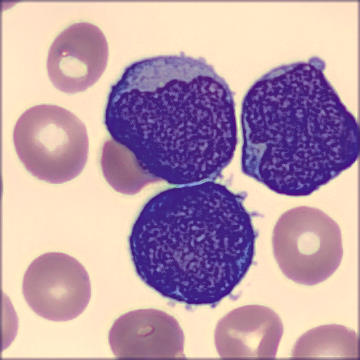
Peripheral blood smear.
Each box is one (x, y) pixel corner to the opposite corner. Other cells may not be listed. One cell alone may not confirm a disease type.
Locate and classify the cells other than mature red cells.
Undifferentiated blast: (100, 50) to (239, 191)
Undifferentiated blast: (126, 181) to (257, 307)
Undifferentiated blast: (238, 55) to (359, 198)
3 cells are marked: undifferentiated blast (3).